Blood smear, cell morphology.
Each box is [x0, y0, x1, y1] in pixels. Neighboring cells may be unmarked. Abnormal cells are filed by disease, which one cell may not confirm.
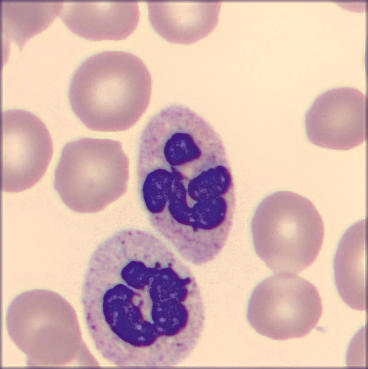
Neutrophil: [50, 224, 229, 352]
Neutrophil: [133, 105, 237, 265]